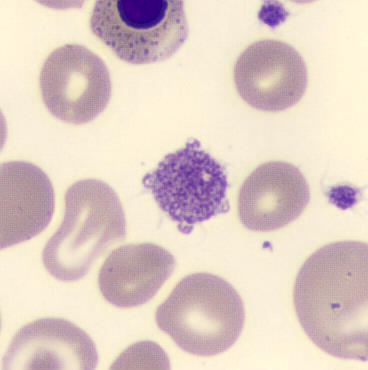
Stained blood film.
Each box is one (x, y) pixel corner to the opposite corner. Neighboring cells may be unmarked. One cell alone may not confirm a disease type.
(98, 0) to (205, 44): erythroblast
(142, 143) to (233, 229): giant platelet